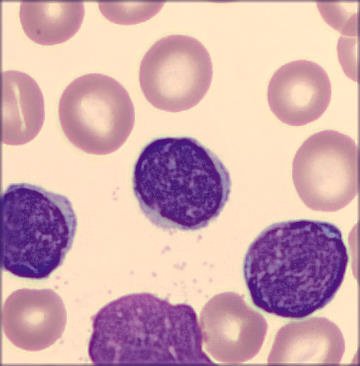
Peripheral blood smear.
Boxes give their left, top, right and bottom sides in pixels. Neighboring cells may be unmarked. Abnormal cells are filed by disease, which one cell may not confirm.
Chronic lymphocytic leukemia cell: left=0, top=180, right=77, bottom=280
Lysed cell: left=96, top=285, right=203, bottom=366
Chronic lymphocytic leukemia cell: left=130, top=133, right=231, bottom=232
Chronic lymphocytic leukemia cell: left=241, top=216, right=348, bottom=318
4 cells are marked: chronic lymphocytic leukemia cell (3) and lysed cell (1).